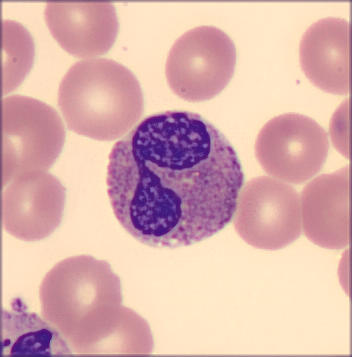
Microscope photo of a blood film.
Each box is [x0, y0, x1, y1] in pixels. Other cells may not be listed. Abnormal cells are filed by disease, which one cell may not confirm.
Eosinophil: [0, 296, 78, 356]
Eosinophil: [104, 109, 243, 251]